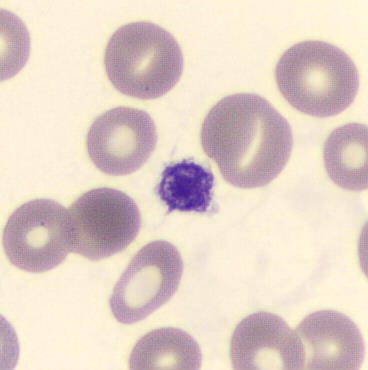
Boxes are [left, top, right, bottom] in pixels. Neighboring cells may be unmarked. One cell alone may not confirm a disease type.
Microscope photo of a blood film.
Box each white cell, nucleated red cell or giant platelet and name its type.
Giant platelet: [143, 159, 225, 207]